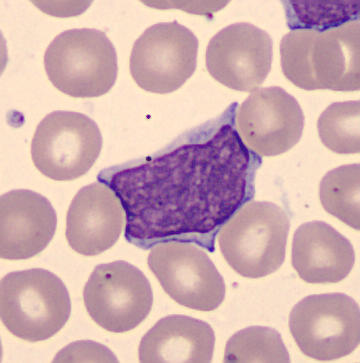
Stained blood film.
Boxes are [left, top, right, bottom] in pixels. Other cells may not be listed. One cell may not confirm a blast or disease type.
Mantle cell lymphoma cell: [96, 112, 260, 256]